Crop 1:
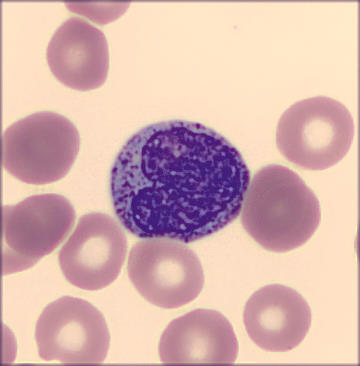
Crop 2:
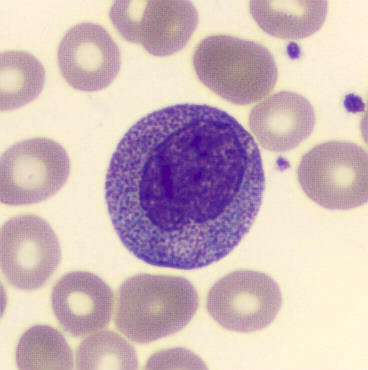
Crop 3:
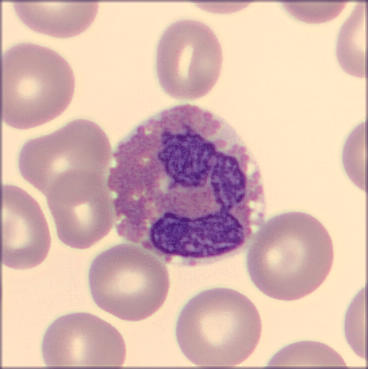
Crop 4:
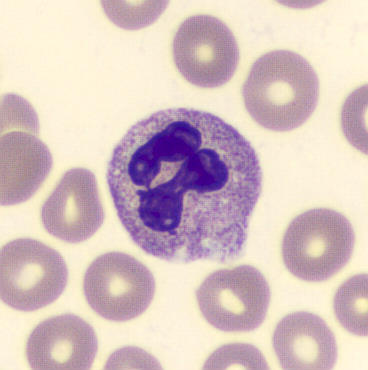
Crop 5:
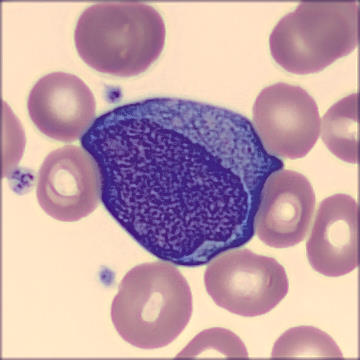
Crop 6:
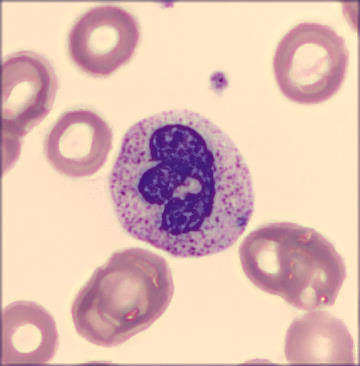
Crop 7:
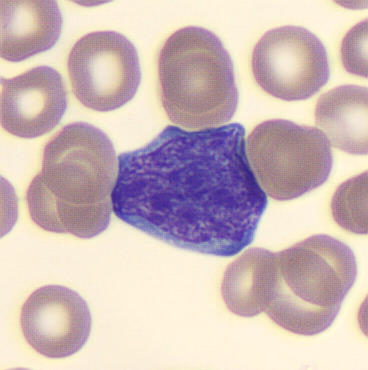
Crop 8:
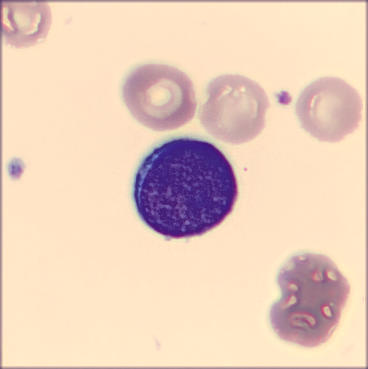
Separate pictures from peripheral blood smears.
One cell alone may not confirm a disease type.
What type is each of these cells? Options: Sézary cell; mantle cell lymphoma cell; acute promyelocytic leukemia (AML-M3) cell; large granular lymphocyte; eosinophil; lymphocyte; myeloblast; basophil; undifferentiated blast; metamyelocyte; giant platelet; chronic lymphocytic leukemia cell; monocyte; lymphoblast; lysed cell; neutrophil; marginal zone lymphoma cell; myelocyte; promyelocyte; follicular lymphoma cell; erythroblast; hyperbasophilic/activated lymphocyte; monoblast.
Crop 1: metamyelocyte
Crop 2: promyelocyte
Crop 3: eosinophil
Crop 4: neutrophil
Crop 5: myeloblast
Crop 6: neutrophil
Crop 7: mantle cell lymphoma cell
Crop 8: lymphoblast